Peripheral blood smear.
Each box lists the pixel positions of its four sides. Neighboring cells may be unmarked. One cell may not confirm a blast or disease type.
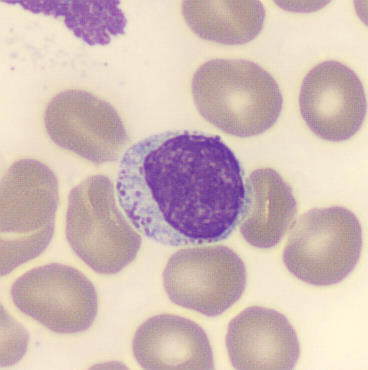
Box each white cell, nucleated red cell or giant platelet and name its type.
Lysed cell: left=0, top=0, right=106, bottom=57
Large granular lymphocyte: left=115, top=125, right=249, bottom=248